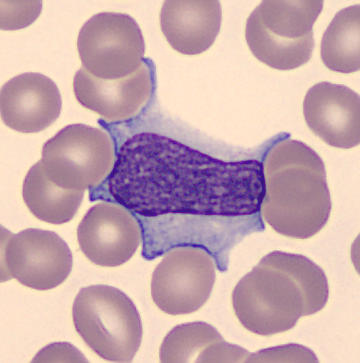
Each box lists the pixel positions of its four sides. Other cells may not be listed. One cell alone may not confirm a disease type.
Peripheral blood smear.
left=92, top=107, right=267, bottom=272: hyperbasophilic/activated lymphocyte